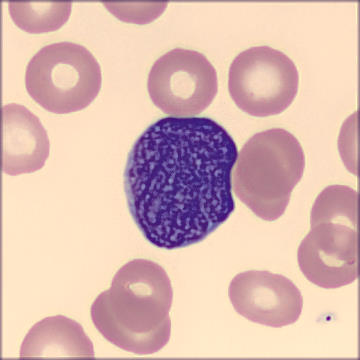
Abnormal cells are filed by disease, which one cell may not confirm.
Stained blood film.
Undifferentiated blast.